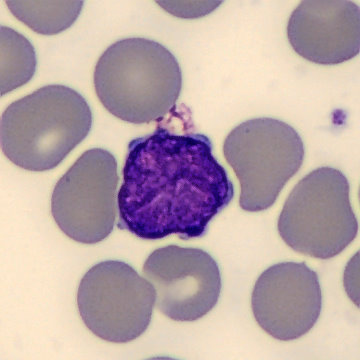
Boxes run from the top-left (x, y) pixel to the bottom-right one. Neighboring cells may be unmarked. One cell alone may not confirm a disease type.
Microscope photo of a blood film.
Follicular lymphoma cell: (114, 102) to (235, 242)